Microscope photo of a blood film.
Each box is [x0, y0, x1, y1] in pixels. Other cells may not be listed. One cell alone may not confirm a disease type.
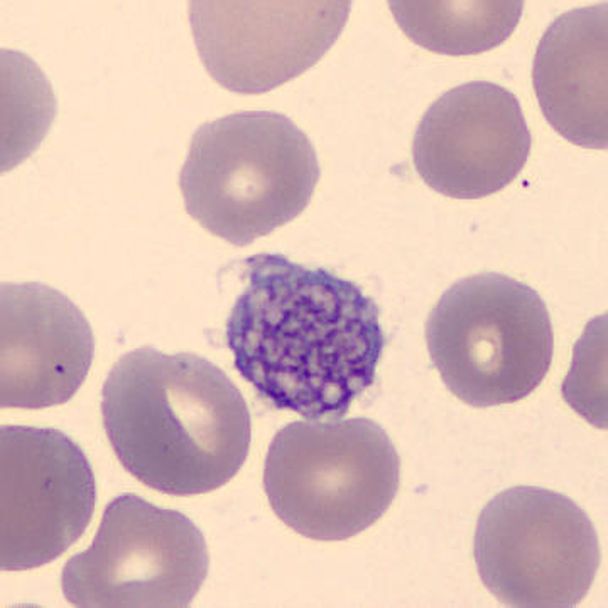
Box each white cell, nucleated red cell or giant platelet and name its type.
Giant platelet: [224, 250, 385, 421]